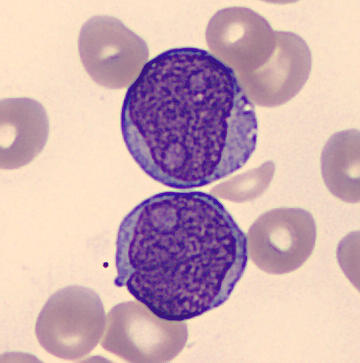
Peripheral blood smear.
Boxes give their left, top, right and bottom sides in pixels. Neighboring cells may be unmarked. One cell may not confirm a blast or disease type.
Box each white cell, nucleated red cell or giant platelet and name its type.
Lymphoblast: left=112, top=188, right=249, bottom=323
Lymphoblast: left=119, top=44, right=257, bottom=194